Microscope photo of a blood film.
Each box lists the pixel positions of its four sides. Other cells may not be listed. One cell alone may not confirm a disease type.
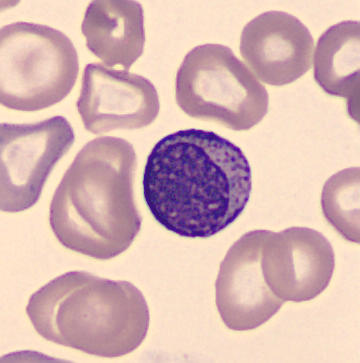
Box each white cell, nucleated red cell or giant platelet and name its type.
Myelocyte: left=141, top=126, right=252, bottom=241